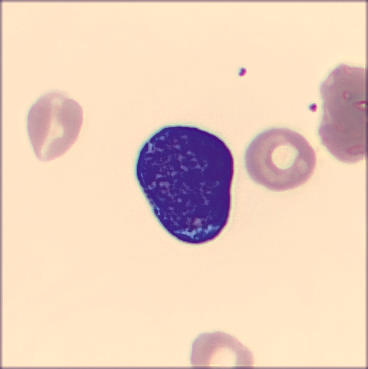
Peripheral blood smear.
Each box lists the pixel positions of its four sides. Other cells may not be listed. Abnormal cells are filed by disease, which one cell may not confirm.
left=133, top=121, right=235, bottom=244: lymphoblast